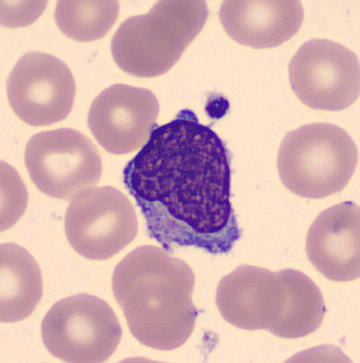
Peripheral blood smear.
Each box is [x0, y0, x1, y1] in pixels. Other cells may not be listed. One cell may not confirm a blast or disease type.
Hyperbasophilic/activated lymphocyte: [122, 109, 242, 256]